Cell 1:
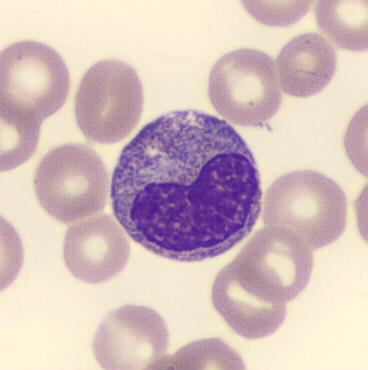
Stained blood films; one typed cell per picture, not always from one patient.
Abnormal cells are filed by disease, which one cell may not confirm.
Metamyelocyte.
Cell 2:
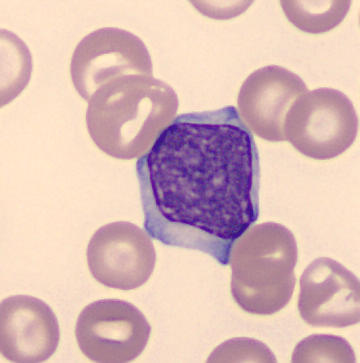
Hyperbasophilic/activated lymphocyte.
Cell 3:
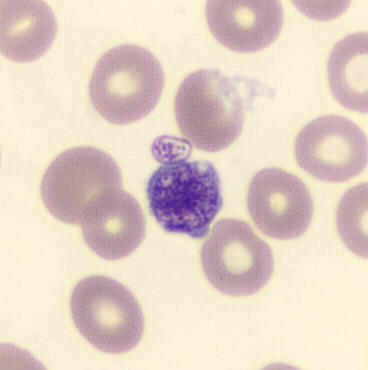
Giant platelet.